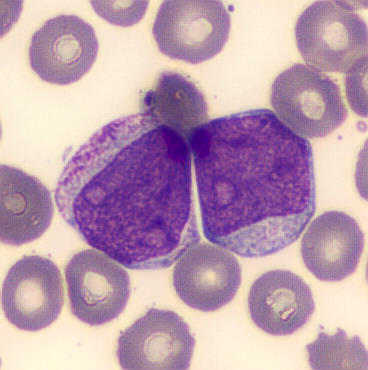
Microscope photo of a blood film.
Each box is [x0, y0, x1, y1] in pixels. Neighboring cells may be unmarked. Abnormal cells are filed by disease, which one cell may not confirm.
[43, 85, 196, 270]: myeloblast
[195, 101, 324, 254]: myeloblast